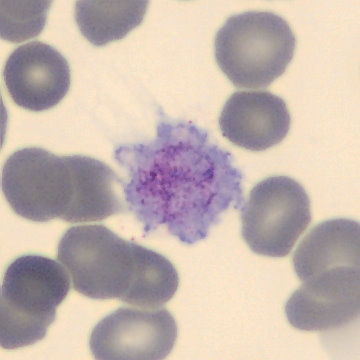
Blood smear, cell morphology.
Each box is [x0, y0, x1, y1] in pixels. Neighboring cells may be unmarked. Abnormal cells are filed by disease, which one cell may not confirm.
Giant platelet: [116, 117, 247, 246]